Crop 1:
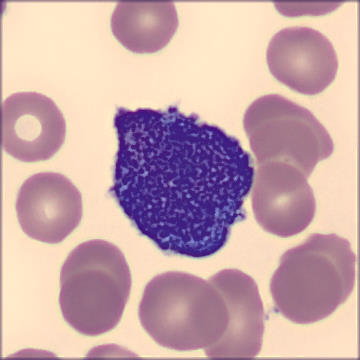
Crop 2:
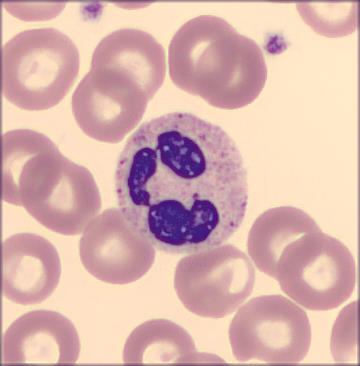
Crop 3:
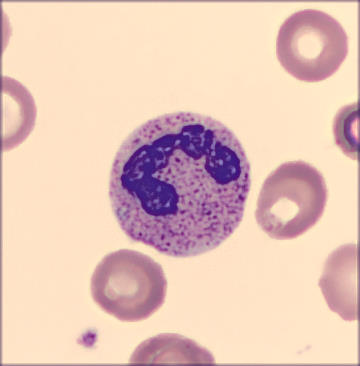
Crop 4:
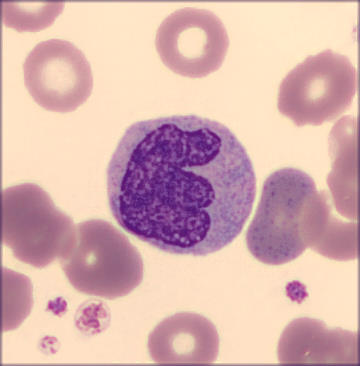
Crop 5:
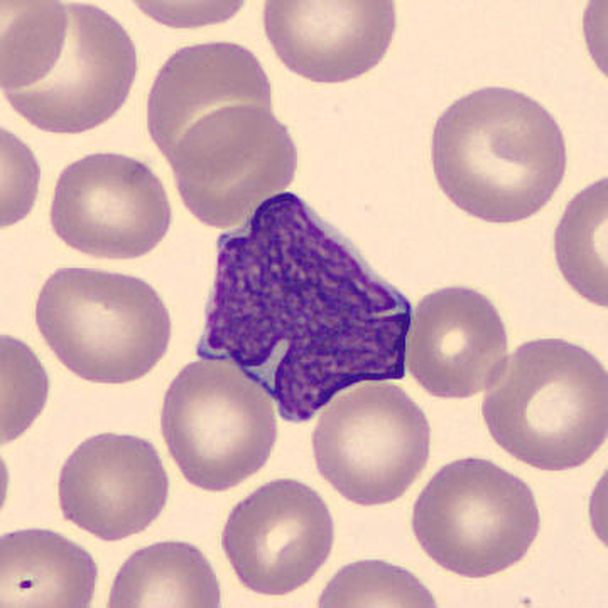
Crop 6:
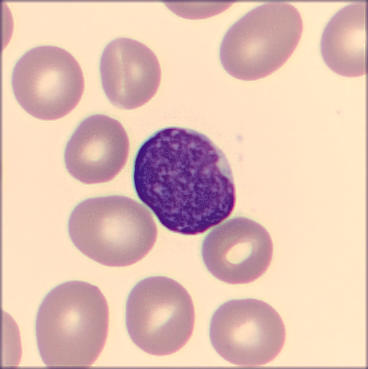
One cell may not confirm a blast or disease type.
Cells from blood smears; they may come from different patients.
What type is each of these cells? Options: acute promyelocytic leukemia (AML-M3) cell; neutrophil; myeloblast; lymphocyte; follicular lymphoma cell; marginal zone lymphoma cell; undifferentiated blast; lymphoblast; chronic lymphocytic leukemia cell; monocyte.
Crop 1: acute promyelocytic leukemia (AML-M3) cell
Crop 2: neutrophil
Crop 3: neutrophil
Crop 4: monocyte
Crop 5: follicular lymphoma cell
Crop 6: lymphoblast